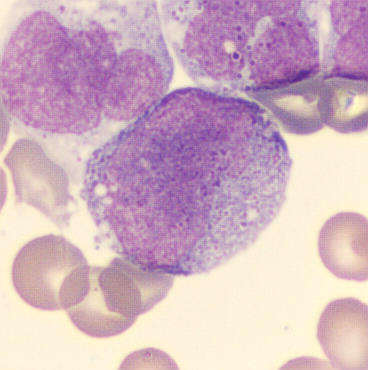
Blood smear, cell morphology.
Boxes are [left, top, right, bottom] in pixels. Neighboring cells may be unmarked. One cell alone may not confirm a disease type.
[6, 19, 168, 169]: monoblast
[82, 83, 295, 279]: monoblast